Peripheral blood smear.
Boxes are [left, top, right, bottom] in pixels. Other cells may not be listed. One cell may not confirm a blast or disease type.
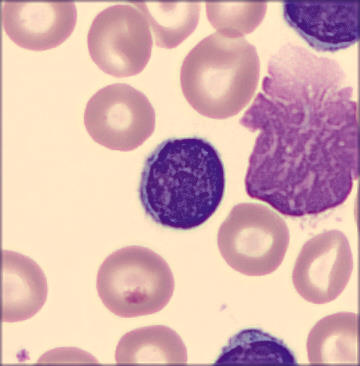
Chronic lymphocytic leukemia cell: [138, 134, 226, 230]
Lysed cell: [235, 50, 353, 220]